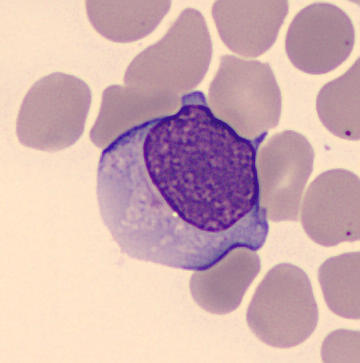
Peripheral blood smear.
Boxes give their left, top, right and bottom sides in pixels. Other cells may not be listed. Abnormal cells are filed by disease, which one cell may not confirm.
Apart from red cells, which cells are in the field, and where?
Hyperbasophilic/activated lymphocyte: left=96, top=93, right=266, bottom=272